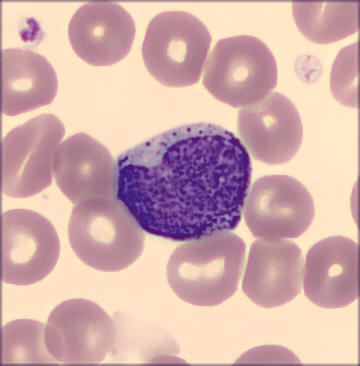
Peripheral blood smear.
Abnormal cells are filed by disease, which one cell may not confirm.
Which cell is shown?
Metamyelocyte.